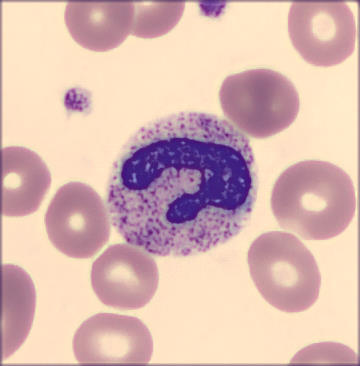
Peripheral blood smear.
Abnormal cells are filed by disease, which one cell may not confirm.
This is a neutrophil.